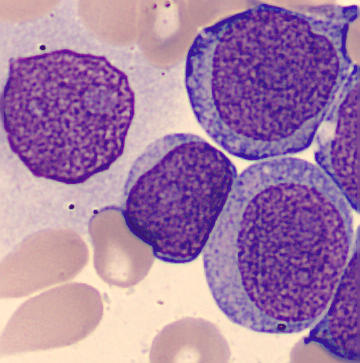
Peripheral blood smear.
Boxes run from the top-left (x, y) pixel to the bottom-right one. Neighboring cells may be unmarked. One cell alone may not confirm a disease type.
3 cells are marked: monoblast (3).
(120, 129) to (237, 266): monoblast
(184, 9) to (338, 156): monoblast
(197, 162) to (356, 363): monoblast